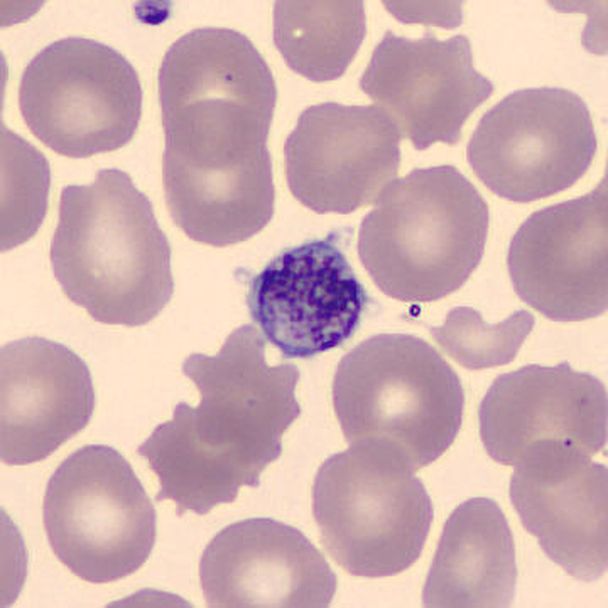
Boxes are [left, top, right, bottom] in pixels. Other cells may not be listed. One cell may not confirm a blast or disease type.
Blood smear, cell morphology.
[245, 230, 370, 362]: giant platelet